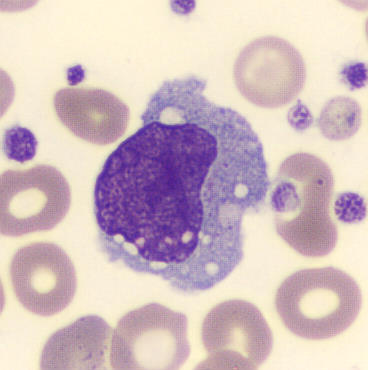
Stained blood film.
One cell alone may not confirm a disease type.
Monocyte.